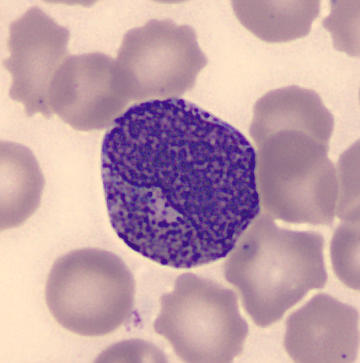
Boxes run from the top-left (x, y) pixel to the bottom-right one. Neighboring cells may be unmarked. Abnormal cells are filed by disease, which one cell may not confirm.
Microscope photo of a blood film.
Promyelocyte: (98, 95) to (259, 270)